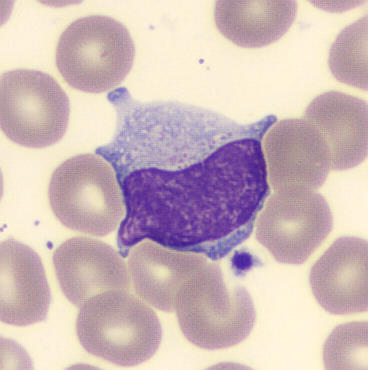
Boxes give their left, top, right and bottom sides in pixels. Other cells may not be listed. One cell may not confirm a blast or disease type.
Microscope photo of a blood film.
left=98, top=99, right=272, bottom=260: hyperbasophilic/activated lymphocyte